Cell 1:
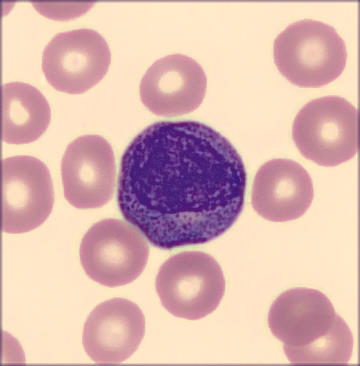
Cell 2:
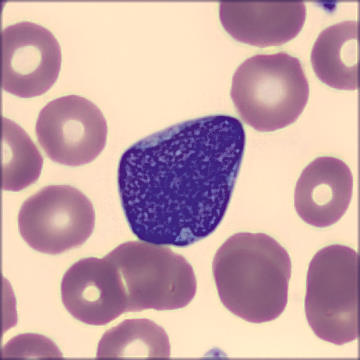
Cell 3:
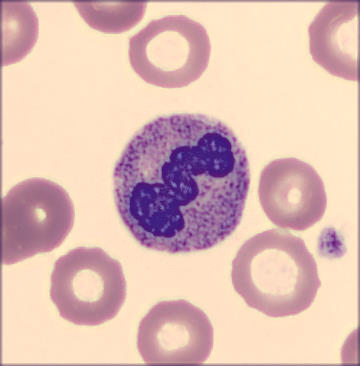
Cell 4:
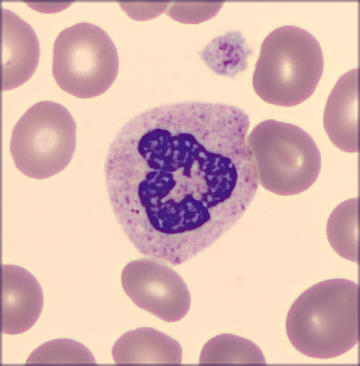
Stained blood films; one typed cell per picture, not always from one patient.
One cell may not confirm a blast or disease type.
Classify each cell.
Cell 1: myelocyte
Cell 2: undifferentiated blast
Cell 3: neutrophil
Cell 4: neutrophil